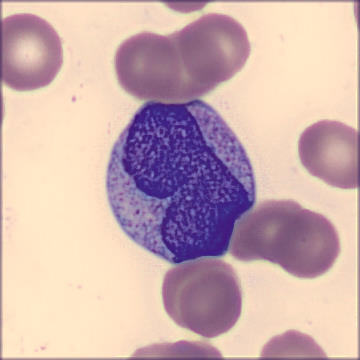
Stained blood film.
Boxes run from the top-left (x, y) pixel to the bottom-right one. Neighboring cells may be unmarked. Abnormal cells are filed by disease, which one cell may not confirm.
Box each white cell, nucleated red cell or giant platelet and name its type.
Acute promyelocytic leukemia (AML-M3) cell: (102, 99) to (257, 263)